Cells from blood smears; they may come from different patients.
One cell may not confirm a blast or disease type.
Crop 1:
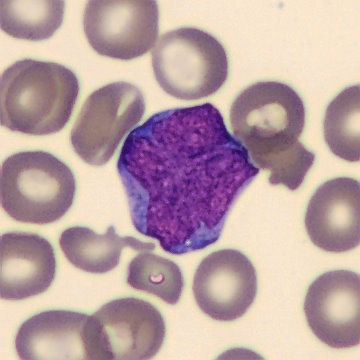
Undifferentiated blast.
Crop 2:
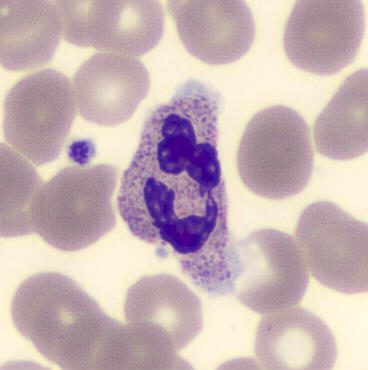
Neutrophil.
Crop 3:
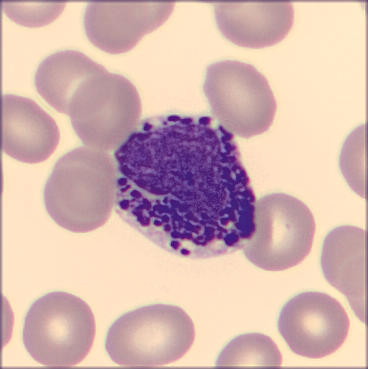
Basophil.